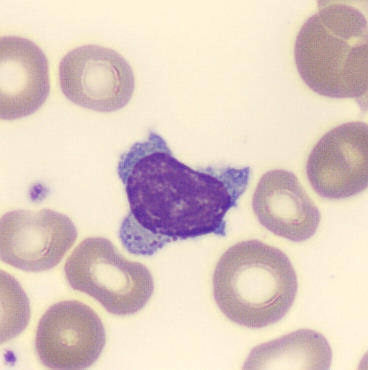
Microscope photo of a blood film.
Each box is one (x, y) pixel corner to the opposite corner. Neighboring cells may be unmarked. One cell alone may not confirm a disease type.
(111, 129) to (252, 259): large granular lymphocyte